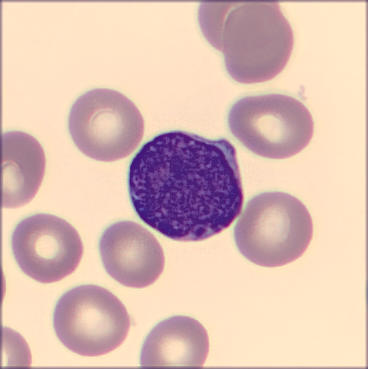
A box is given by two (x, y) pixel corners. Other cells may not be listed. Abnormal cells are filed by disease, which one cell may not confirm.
Peripheral blood smear.
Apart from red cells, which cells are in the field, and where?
Lymphoblast: (126, 127)-(244, 242)